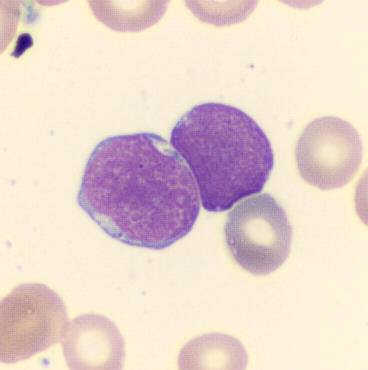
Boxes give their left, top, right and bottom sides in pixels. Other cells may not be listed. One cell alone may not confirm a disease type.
Stained blood film.
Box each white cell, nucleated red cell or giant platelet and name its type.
Lymphoblast: left=75, top=128, right=202, bottom=253
Lymphoblast: left=170, top=100, right=275, bottom=211